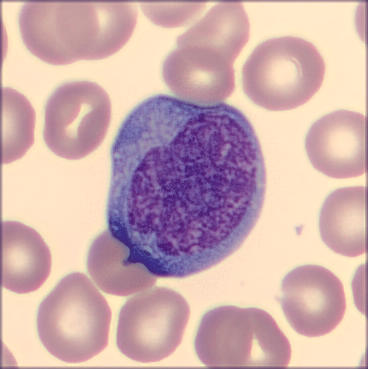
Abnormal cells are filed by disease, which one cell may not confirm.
Peripheral blood smear.
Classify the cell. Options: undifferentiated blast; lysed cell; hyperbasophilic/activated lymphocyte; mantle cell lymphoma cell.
Hyperbasophilic/activated lymphocyte.